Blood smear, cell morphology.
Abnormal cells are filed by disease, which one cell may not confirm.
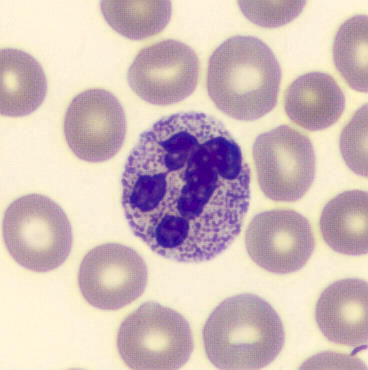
Cell type: neutrophil.